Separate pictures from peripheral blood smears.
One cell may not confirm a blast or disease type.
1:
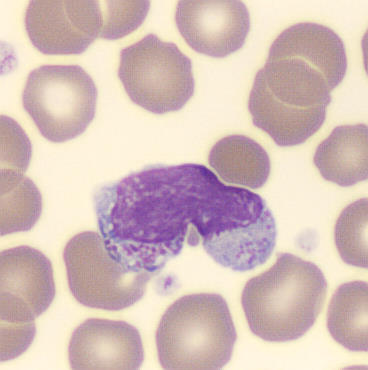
Large granular lymphocyte.
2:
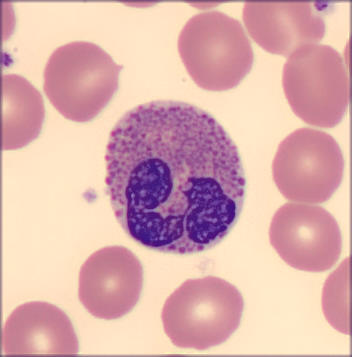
Eosinophil.